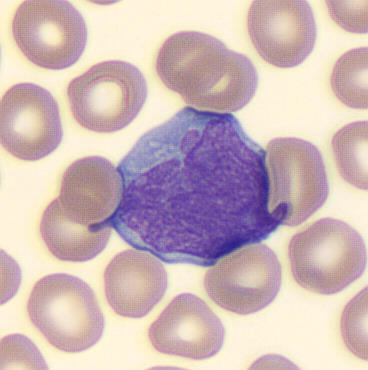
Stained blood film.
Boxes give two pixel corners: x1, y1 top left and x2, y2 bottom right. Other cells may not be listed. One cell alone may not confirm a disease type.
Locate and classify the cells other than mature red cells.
Mantle cell lymphoma cell: x1=108 y1=102 x2=286 y2=271